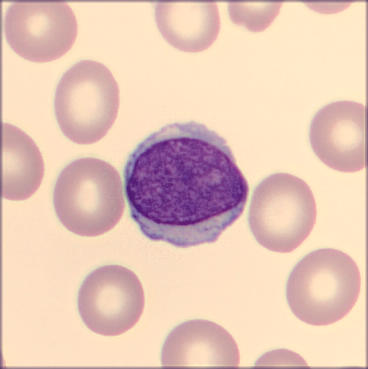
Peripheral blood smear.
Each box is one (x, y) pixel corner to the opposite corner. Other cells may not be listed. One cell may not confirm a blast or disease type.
Marginal zone lymphoma cell: (121, 119) to (249, 248)